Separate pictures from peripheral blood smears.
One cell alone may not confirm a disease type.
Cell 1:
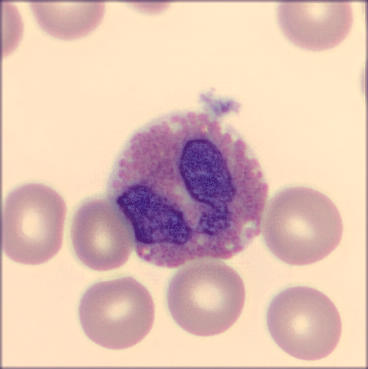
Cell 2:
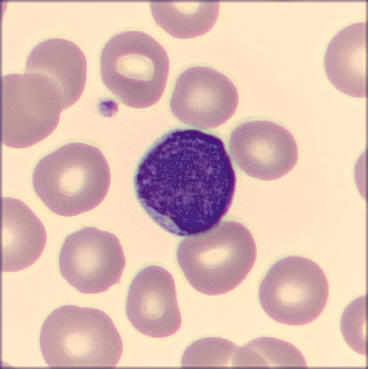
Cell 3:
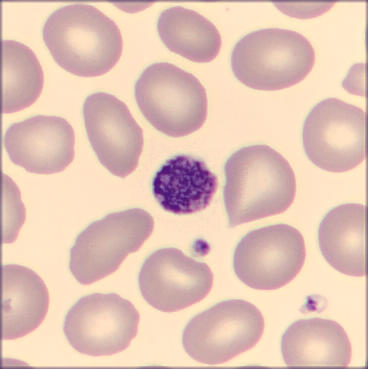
Cell 1: eosinophil
Cell 2: chronic lymphocytic leukemia cell
Cell 3: giant platelet